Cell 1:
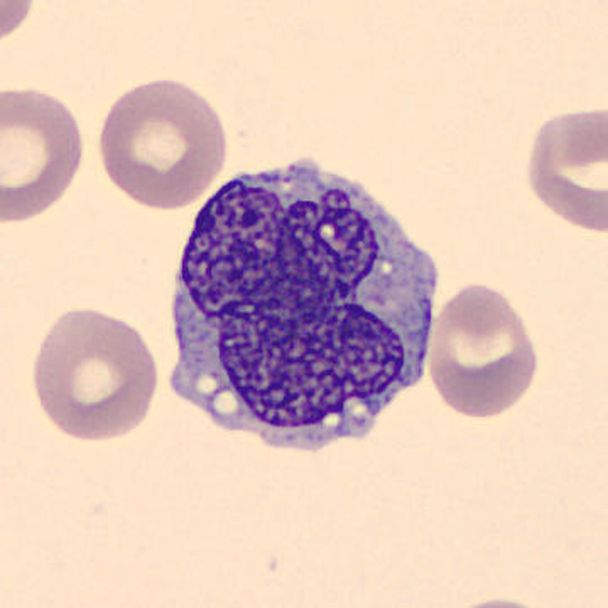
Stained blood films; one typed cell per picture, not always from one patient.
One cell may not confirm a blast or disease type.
Monoblast.
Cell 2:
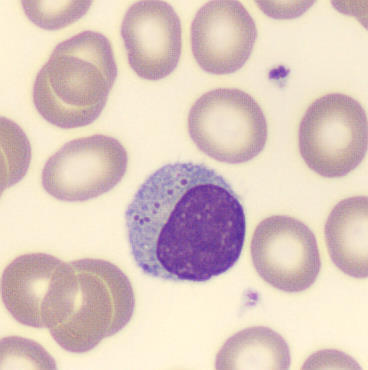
Large granular lymphocyte.
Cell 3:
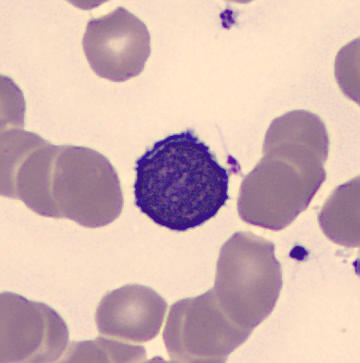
Hyperbasophilic/activated lymphocyte.
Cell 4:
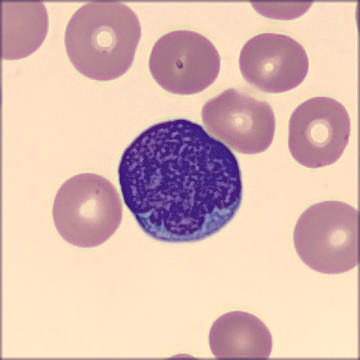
Lymphoblast.